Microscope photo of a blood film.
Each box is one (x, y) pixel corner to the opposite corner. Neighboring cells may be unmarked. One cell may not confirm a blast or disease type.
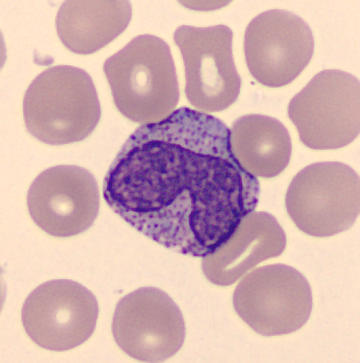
Metamyelocyte: (101, 103) to (258, 256)